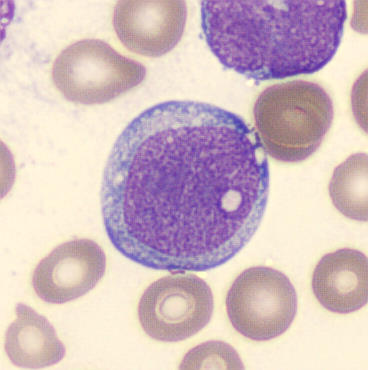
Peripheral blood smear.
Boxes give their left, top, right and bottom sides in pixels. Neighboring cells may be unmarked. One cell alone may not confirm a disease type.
Monoblast: left=96, top=97, right=274, bottom=275
Monoblast: left=198, top=0, right=338, bottom=82